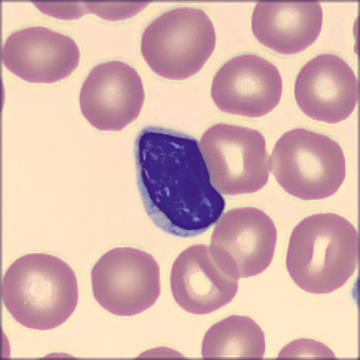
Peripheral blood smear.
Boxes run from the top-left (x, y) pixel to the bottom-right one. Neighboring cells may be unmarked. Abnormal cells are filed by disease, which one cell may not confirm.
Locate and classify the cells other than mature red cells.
Chronic lymphocytic leukemia cell: (131, 123) to (224, 237)